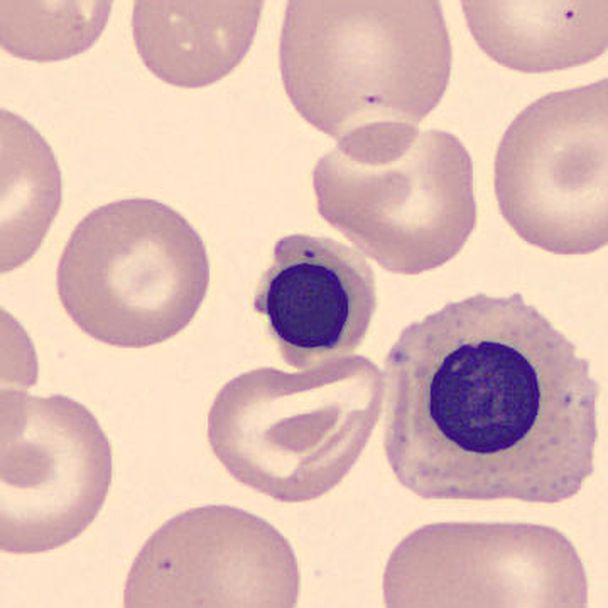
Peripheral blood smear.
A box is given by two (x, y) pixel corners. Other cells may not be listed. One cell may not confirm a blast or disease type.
(256, 229)-(377, 366): erythroblast
(384, 291)-(601, 509): erythroblast